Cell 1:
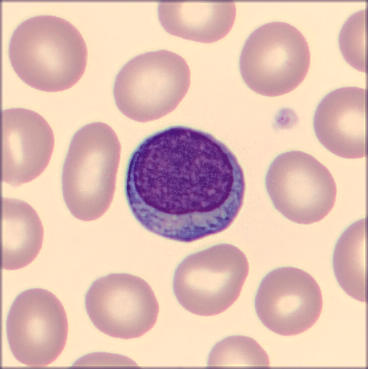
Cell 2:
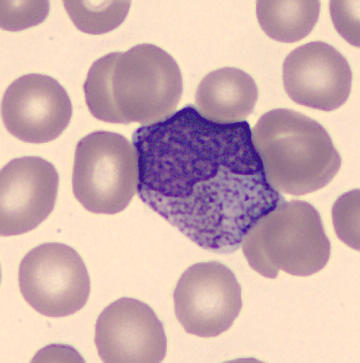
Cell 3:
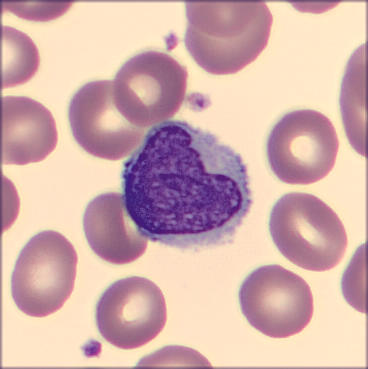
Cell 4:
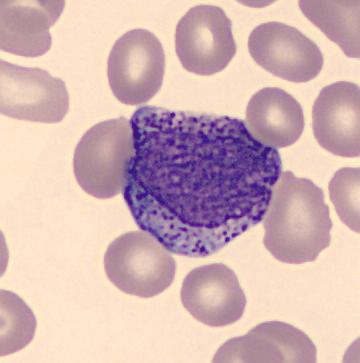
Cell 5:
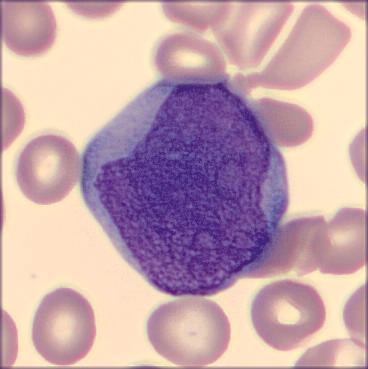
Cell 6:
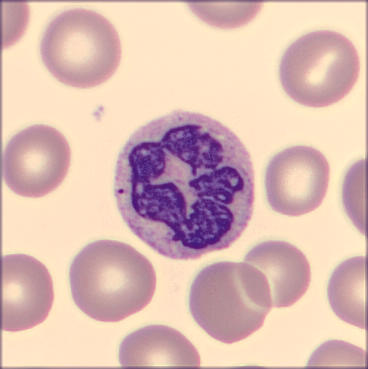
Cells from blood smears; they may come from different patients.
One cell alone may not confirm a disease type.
Cell 1: lymphocyte
Cell 2: metamyelocyte or myelocyte (labeled differently on repeated readings)
Cell 3: lymphocyte
Cell 4: promyelocyte
Cell 5: monoblast
Cell 6: neutrophil